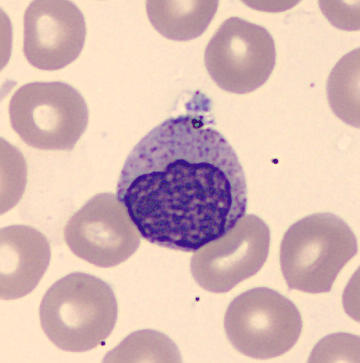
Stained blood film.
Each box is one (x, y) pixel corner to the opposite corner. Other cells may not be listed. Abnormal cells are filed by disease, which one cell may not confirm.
Myelocyte: (115, 100) to (249, 255)